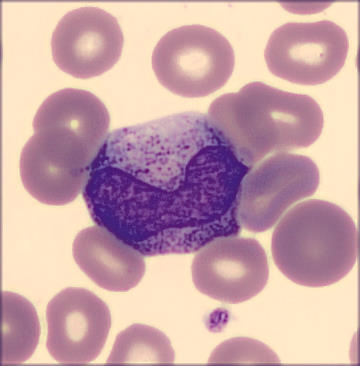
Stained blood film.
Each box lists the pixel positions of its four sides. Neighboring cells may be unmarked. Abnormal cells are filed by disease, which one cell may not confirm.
Metamyelocyte: left=83, top=109, right=248, bottom=259